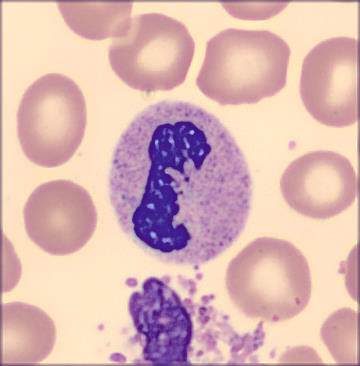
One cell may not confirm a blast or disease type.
Microscope photo of a blood film.
Neutrophil.